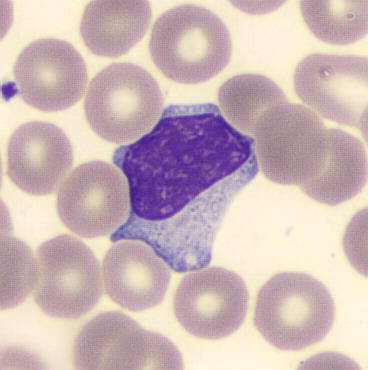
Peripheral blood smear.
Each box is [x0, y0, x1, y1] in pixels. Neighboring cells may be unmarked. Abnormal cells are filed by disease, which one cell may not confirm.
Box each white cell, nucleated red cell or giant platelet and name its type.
Hyperbasophilic/activated lymphocyte: [109, 101, 259, 274]